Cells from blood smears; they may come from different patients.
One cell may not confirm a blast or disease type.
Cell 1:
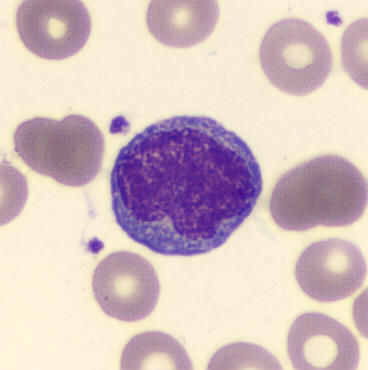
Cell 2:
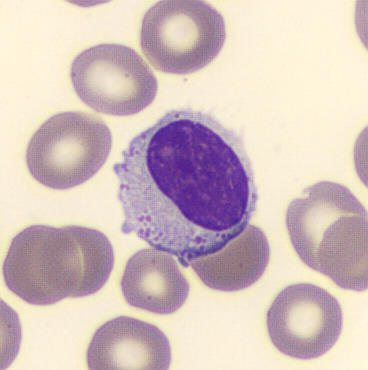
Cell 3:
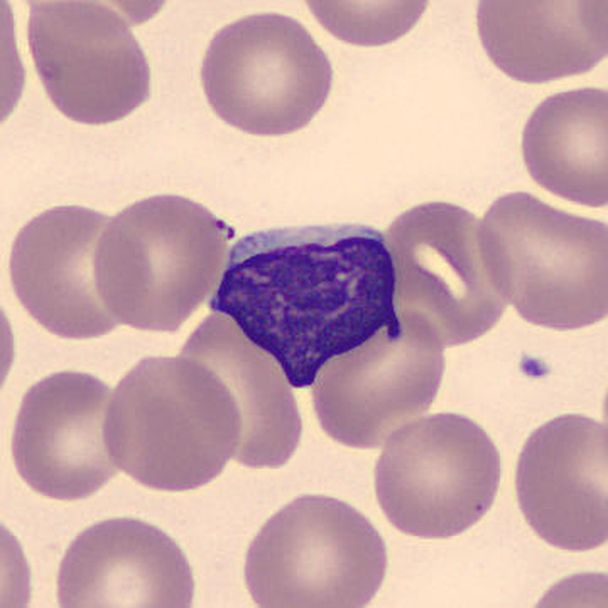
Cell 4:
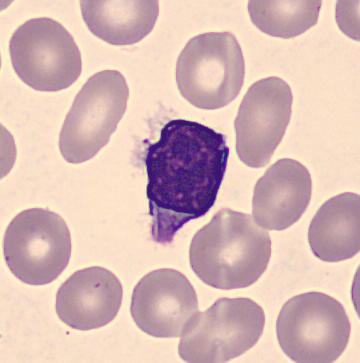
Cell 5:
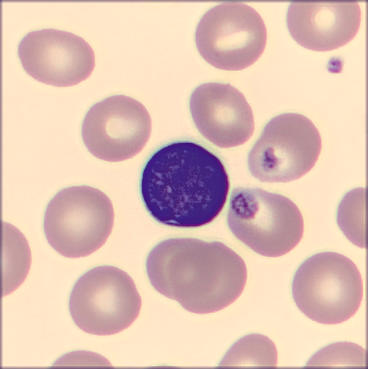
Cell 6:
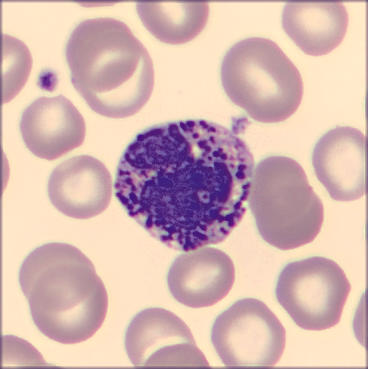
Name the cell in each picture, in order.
Cell 1: monocyte
Cell 2: large granular lymphocyte
Cell 3: chronic lymphocytic leukemia cell
Cell 4: lymphocyte
Cell 5: chronic lymphocytic leukemia cell
Cell 6: basophil